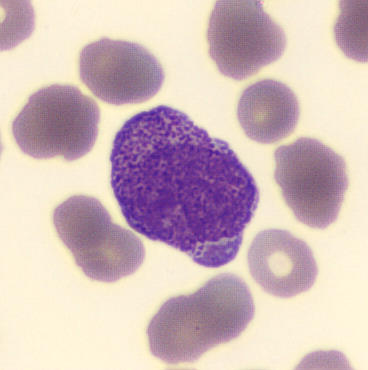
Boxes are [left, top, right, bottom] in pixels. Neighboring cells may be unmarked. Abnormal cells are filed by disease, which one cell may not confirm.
Microscope photo of a blood film.
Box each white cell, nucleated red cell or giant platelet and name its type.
Acute promyelocytic leukemia (AML-M3) cell: [106, 104, 259, 267]